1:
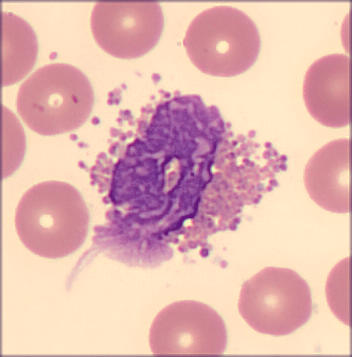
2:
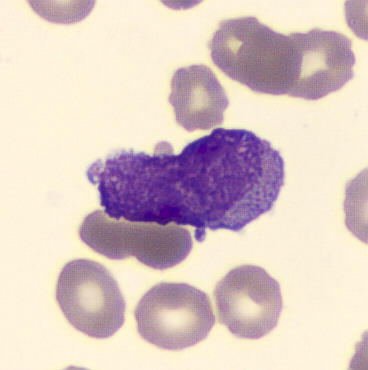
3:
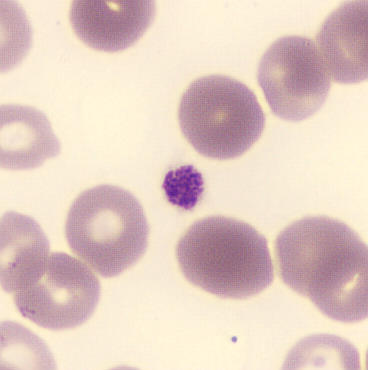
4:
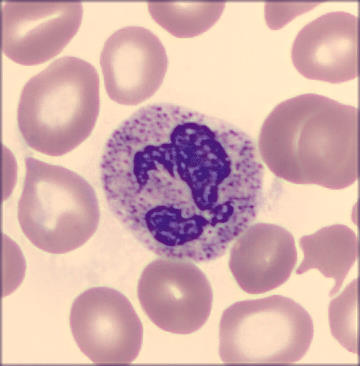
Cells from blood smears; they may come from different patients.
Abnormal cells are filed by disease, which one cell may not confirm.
1: eosinophil
2: acute promyelocytic leukemia (AML-M3) cell
3: giant platelet
4: neutrophil